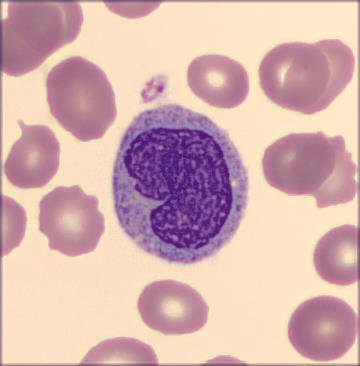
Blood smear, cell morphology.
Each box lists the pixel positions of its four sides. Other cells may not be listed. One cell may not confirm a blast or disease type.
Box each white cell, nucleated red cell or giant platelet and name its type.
Monocyte: left=108, top=104, right=249, bottom=266